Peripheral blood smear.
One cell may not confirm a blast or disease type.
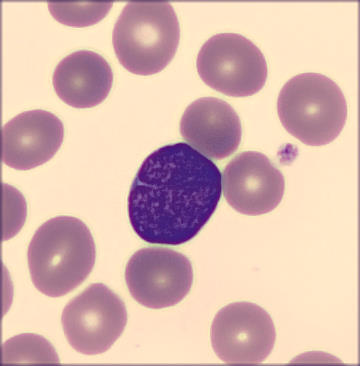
This is a follicular lymphoma cell.